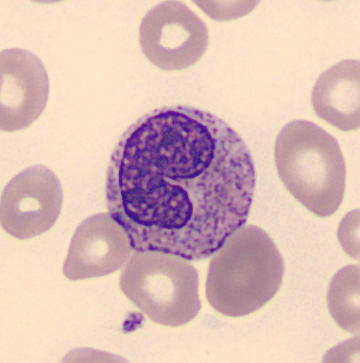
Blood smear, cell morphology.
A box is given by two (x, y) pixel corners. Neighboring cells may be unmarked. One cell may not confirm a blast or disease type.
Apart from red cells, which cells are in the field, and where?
Metamyelocyte: (102, 104)-(255, 262)